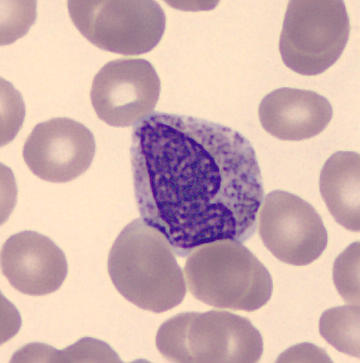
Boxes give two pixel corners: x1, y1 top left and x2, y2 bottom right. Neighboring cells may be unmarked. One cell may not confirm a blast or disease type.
Stained blood film.
x1=127 y1=108 x2=263 y2=255: metamyelocyte